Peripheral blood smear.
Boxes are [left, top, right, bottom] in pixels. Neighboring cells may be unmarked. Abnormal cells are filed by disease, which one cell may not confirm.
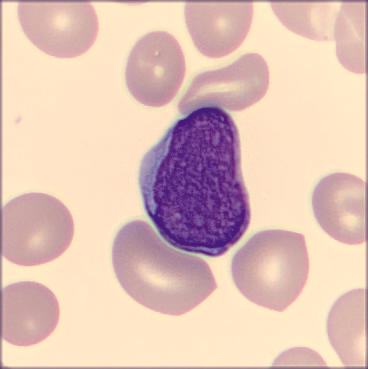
[134, 101, 252, 261]: lymphoblast